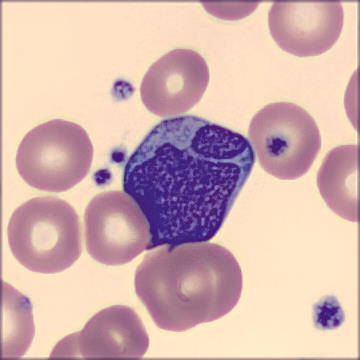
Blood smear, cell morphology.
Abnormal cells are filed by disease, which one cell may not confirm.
This is a myeloblast.